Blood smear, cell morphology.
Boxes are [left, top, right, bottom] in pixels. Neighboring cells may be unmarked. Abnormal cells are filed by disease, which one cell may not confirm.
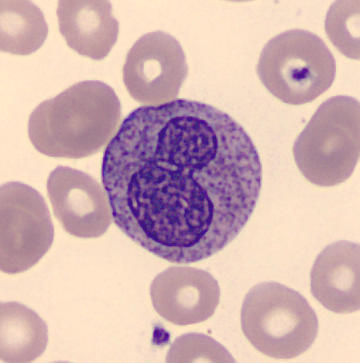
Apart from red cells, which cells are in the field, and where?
Metamyelocyte: [100, 95, 263, 265]